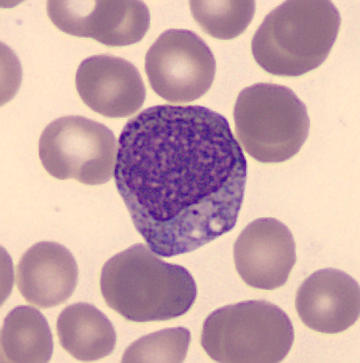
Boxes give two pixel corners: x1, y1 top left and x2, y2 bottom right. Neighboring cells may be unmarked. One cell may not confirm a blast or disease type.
Microscope photo of a blood film.
x1=111 y1=102 x2=249 y2=256: myelocyte